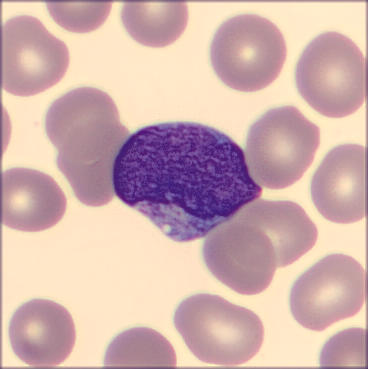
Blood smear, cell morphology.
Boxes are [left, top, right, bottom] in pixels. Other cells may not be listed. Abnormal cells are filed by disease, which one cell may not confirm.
Myeloblast: [111, 117, 259, 244]